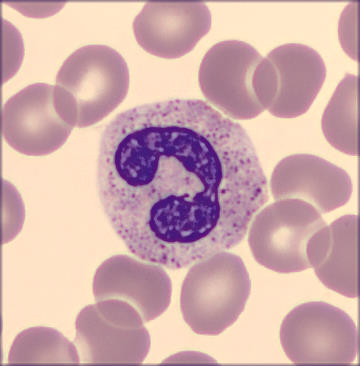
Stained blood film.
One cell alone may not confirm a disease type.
Neutrophil.